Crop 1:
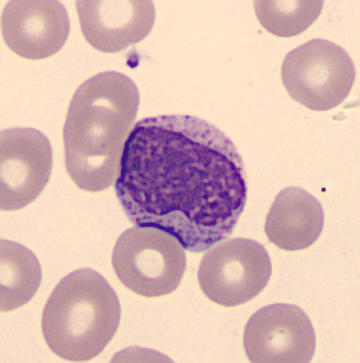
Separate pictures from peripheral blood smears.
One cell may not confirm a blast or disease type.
Metamyelocyte.
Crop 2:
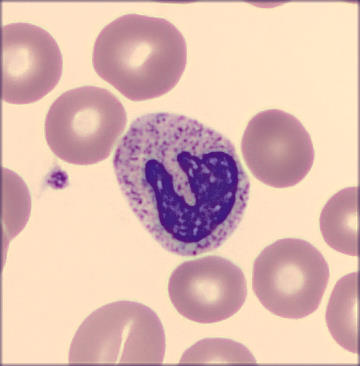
Neutrophil.
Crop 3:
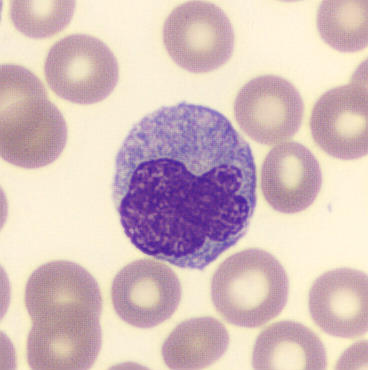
Monocyte.
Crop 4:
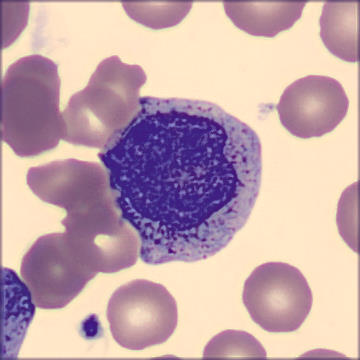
Acute promyelocytic leukemia (AML-M3) cell.
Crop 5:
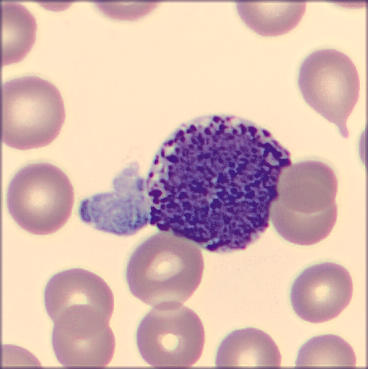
Basophil.
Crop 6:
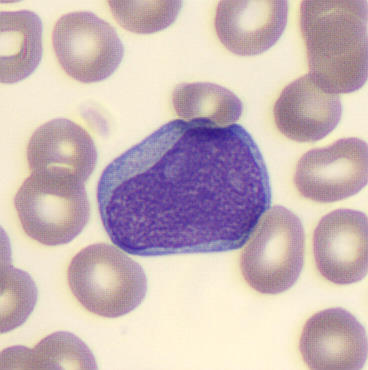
Myeloblast.